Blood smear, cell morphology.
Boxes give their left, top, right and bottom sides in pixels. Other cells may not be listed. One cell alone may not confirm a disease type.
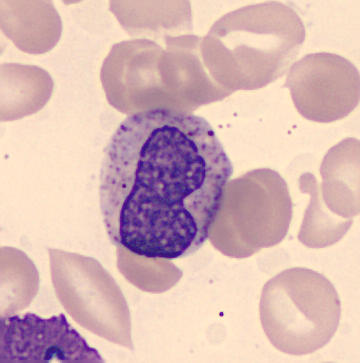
Metamyelocyte: left=95, top=106, right=234, bottom=264